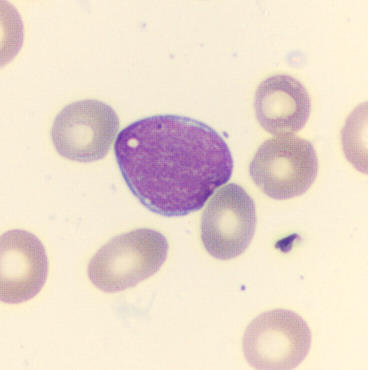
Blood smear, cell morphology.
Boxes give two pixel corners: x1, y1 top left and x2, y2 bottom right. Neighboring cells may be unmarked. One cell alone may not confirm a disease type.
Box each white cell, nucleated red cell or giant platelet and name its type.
Lymphoblast: x1=114 y1=107 x2=232 y2=218